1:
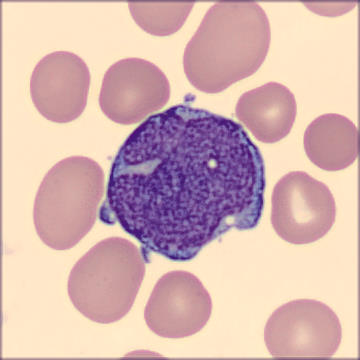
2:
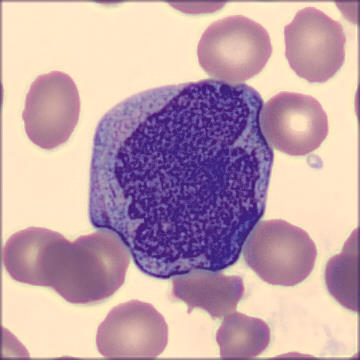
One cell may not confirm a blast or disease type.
Separate pictures from peripheral blood smears.
1: undifferentiated blast
2: acute promyelocytic leukemia (AML-M3) cell